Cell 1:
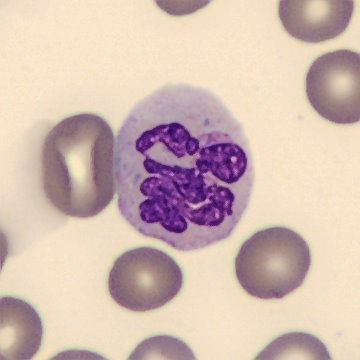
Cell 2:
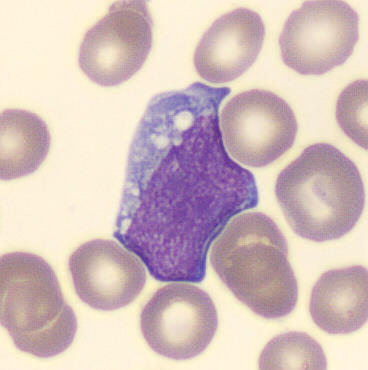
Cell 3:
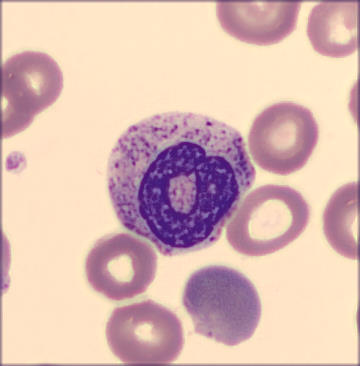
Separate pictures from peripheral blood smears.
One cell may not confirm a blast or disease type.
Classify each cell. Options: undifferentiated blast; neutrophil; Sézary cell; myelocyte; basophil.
Cell 1: neutrophil
Cell 2: undifferentiated blast
Cell 3: neutrophil